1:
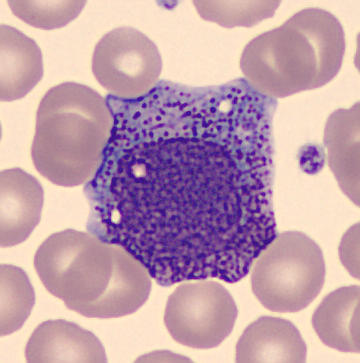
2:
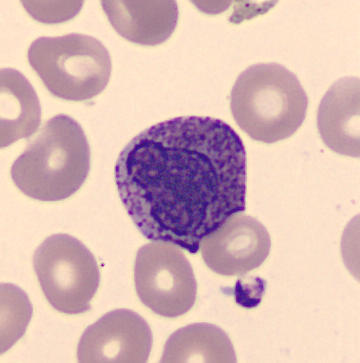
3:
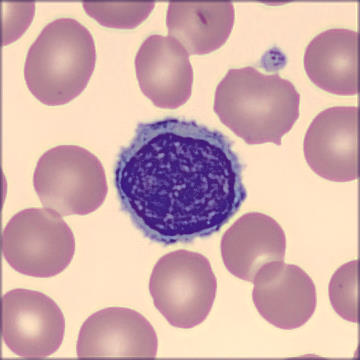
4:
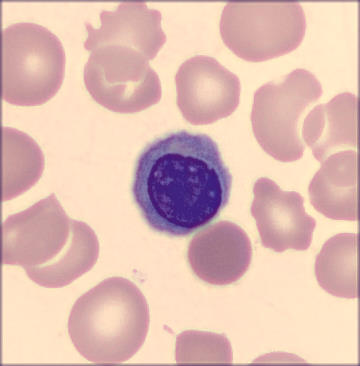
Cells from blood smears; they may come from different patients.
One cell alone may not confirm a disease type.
1: promyelocyte
2: myelocyte
3: chronic lymphocytic leukemia cell
4: erythroblast